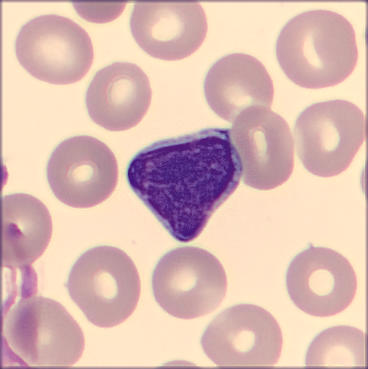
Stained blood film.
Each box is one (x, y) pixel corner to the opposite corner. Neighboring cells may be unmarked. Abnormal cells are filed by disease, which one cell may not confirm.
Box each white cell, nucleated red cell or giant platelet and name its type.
Chronic lymphocytic leukemia cell: (126, 126) to (242, 242)